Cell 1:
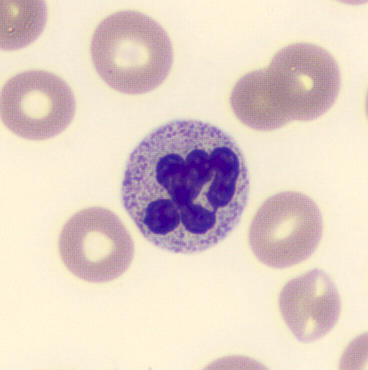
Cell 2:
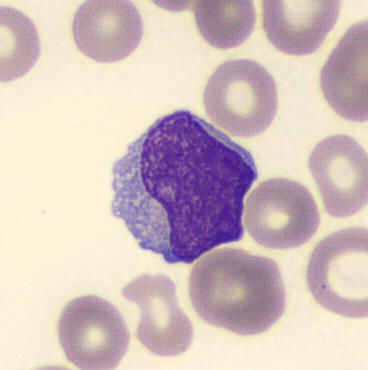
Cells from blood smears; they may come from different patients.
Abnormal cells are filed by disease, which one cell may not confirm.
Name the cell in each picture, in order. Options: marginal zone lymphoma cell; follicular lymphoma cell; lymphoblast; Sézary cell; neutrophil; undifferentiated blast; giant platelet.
Cell 1: neutrophil
Cell 2: undifferentiated blast